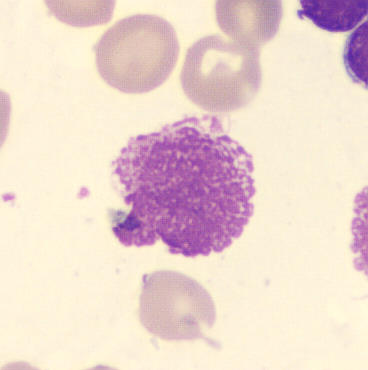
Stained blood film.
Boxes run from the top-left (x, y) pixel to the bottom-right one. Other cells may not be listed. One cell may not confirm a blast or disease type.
(105, 113) to (258, 260): lysed cell